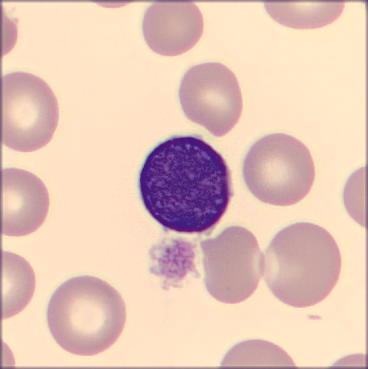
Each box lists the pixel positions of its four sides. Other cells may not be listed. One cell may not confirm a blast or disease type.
Blood smear, cell morphology.
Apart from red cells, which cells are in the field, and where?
Chronic lymphocytic leukemia cell: left=135, top=133, right=232, bottom=234